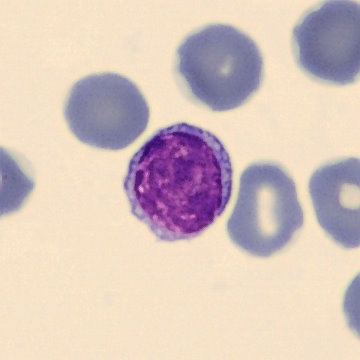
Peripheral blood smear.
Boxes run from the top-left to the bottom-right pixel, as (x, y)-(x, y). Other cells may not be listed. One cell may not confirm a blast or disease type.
(0, 131)-(37, 223): chronic lymphocytic leukemia cell
(123, 120)-(235, 244): chronic lymphocytic leukemia cell